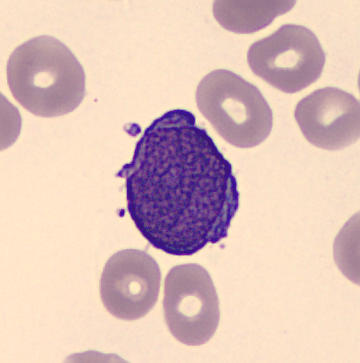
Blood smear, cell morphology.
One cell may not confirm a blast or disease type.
Acute promyelocytic leukemia (AML-M3) cell.